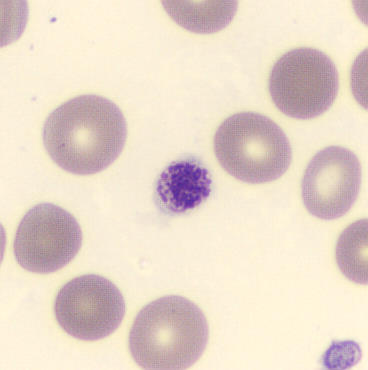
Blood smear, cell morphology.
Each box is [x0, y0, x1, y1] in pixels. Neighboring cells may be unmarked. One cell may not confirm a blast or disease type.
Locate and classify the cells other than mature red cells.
Giant platelet: [145, 147, 210, 219]